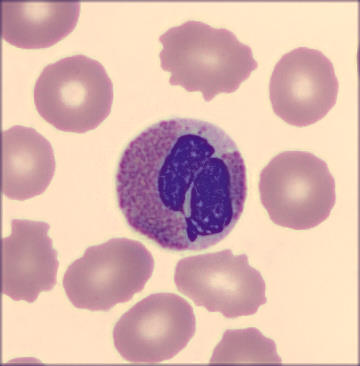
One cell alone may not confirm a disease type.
Blood smear, cell morphology.
Eosinophil.